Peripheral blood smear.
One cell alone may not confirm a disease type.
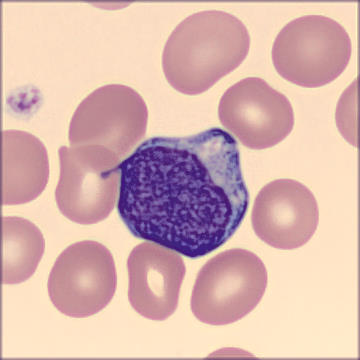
Undifferentiated blast.